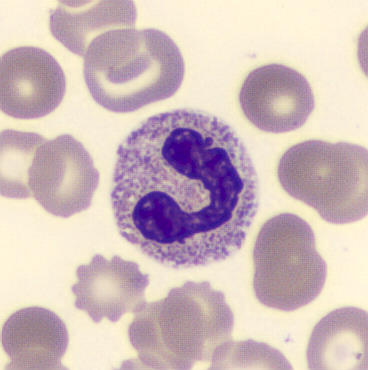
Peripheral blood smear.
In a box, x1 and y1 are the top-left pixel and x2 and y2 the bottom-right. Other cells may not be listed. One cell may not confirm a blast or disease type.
Neutrophil: x1=107 y1=106 x2=260 y2=270